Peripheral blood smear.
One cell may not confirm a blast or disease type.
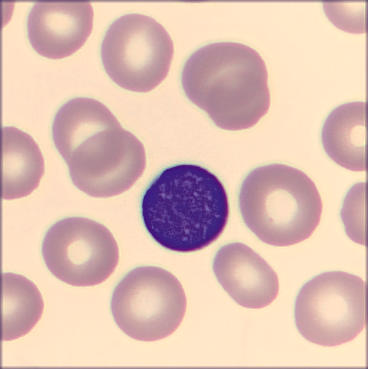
Follicular lymphoma cell.